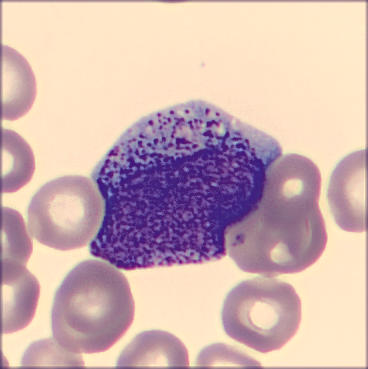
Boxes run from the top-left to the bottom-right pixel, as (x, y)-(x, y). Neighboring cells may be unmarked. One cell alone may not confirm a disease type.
Peripheral blood smear.
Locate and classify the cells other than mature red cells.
Promyelocyte: (83, 98)-(279, 273)